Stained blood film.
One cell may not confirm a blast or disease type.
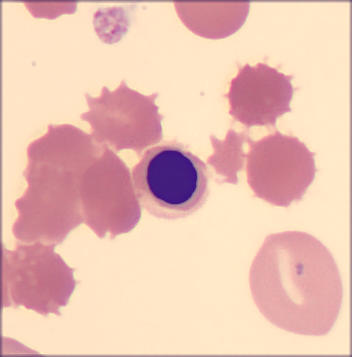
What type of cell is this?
This is an erythroblast.